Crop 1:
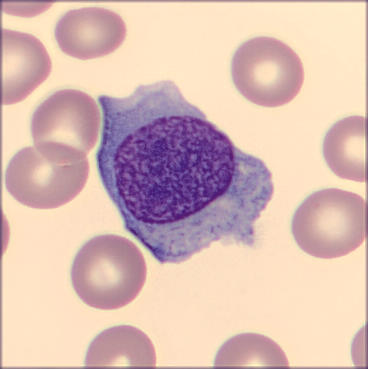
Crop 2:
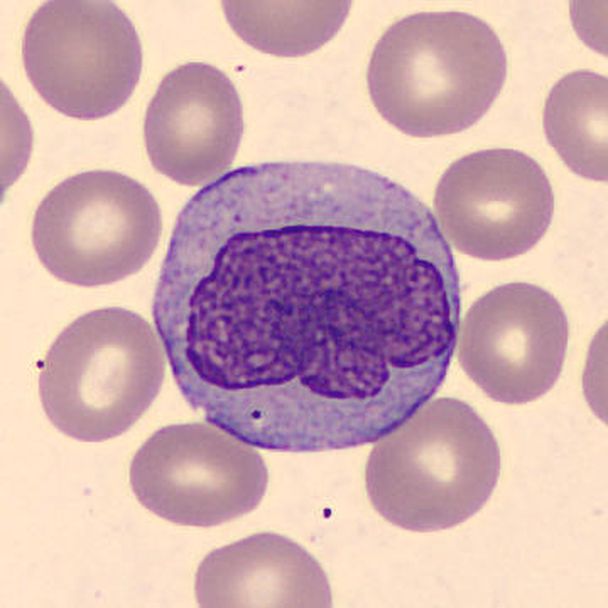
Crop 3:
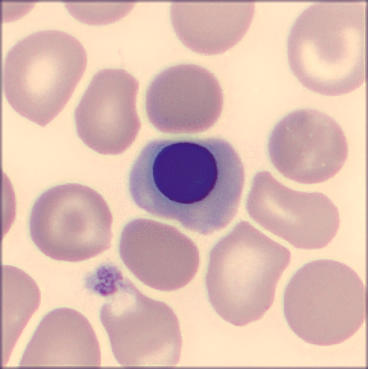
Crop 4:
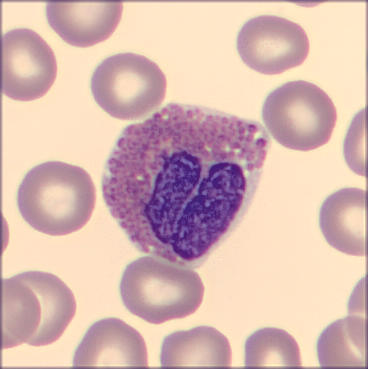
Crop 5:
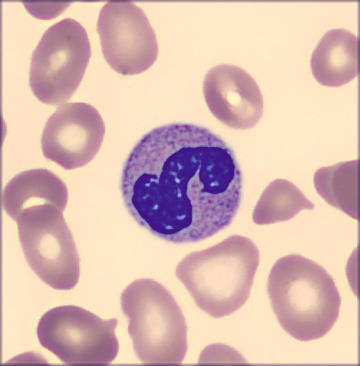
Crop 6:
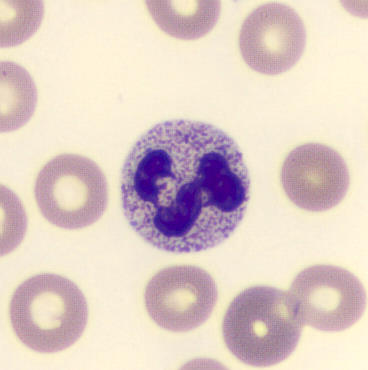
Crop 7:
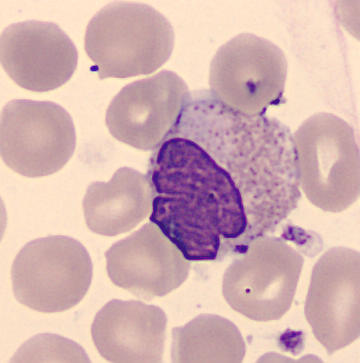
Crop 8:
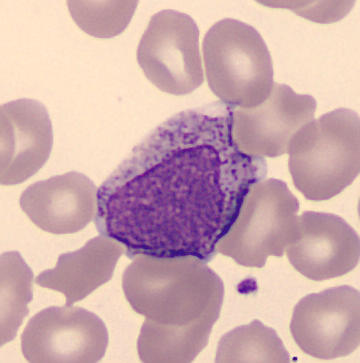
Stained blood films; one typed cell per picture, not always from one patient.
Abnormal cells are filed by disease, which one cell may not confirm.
Crop 1: hyperbasophilic/activated lymphocyte
Crop 2: monocyte
Crop 3: erythroblast
Crop 4: eosinophil
Crop 5: neutrophil
Crop 6: neutrophil
Crop 7: metamyelocyte
Crop 8: myelocyte